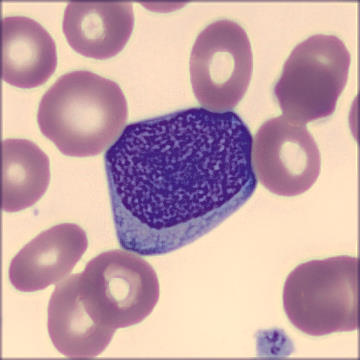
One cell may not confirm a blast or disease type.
Microscope photo of a blood film.
The cell is a myeloblast.